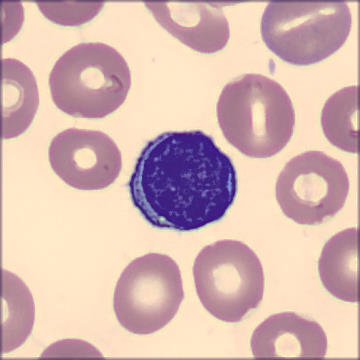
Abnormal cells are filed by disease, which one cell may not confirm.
Blood smear, cell morphology.
Classified as a lymphocyte.